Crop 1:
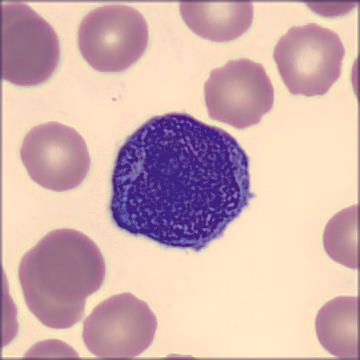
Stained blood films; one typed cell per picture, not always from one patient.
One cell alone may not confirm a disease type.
Acute promyelocytic leukemia (AML-M3) cell.
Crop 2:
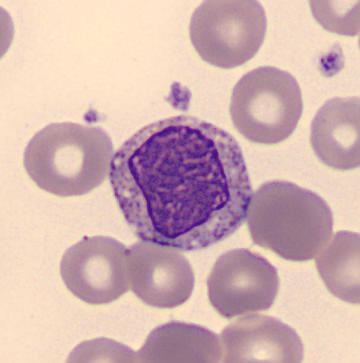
Myelocyte.